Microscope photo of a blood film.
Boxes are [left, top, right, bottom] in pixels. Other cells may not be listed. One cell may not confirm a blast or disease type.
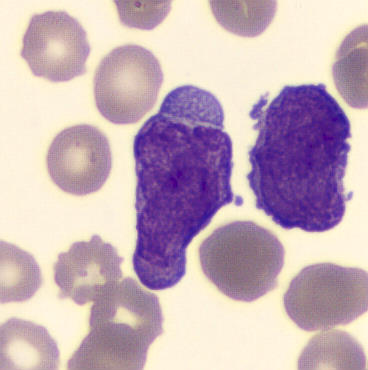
[129, 78, 236, 290]: acute promyelocytic leukemia (AML-M3) cell
[245, 81, 353, 235]: acute promyelocytic leukemia (AML-M3) cell